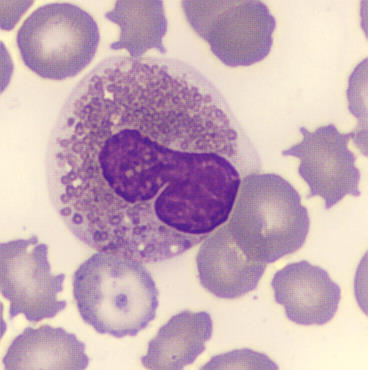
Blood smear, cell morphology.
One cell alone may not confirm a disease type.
Classified as an eosinophil.